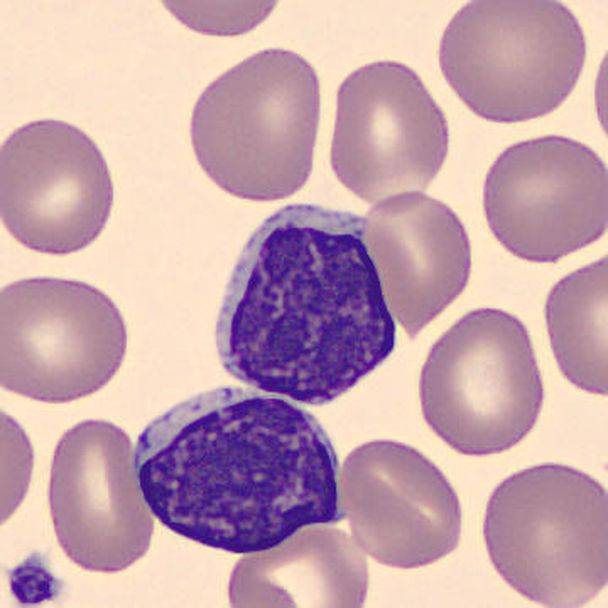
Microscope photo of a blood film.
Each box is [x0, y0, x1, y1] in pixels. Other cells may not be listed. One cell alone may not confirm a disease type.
Chronic lymphocytic leukemia cell: [134, 382, 341, 554]
Chronic lymphocytic leukemia cell: [215, 201, 397, 406]